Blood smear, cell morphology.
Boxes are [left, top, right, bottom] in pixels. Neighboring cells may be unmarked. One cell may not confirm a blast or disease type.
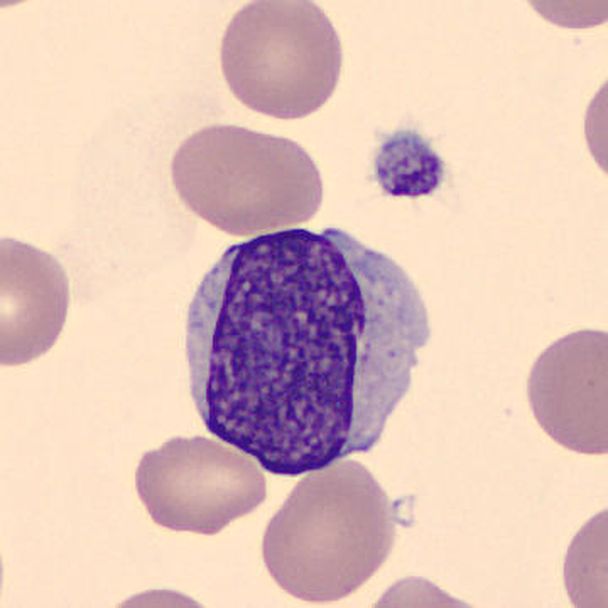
[181, 223, 428, 478]: lymphocyte